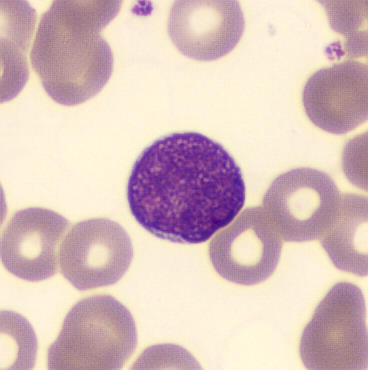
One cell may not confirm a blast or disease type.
Peripheral blood smear.
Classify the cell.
Undifferentiated blast or myeloblast (labeled differently on repeated readings).